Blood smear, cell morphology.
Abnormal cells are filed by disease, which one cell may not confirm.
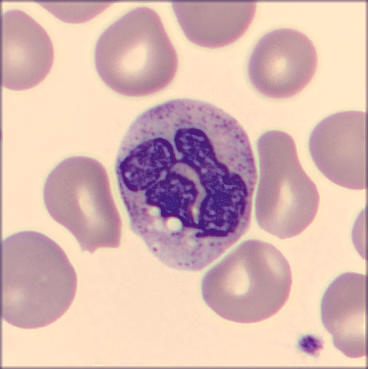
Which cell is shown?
Neutrophil.